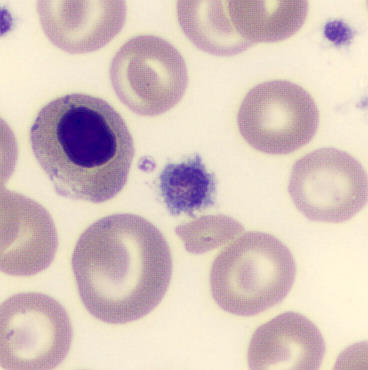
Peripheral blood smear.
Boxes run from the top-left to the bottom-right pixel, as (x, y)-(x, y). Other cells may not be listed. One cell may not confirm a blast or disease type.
Giant platelet: (142, 139)-(246, 253)